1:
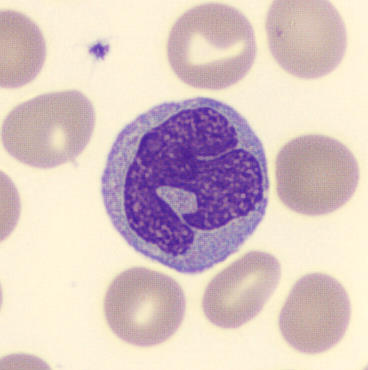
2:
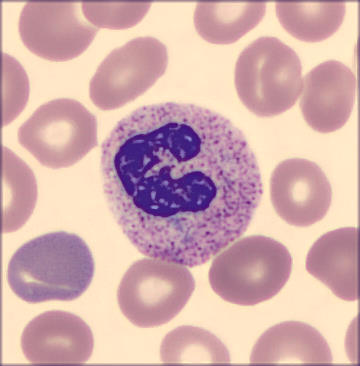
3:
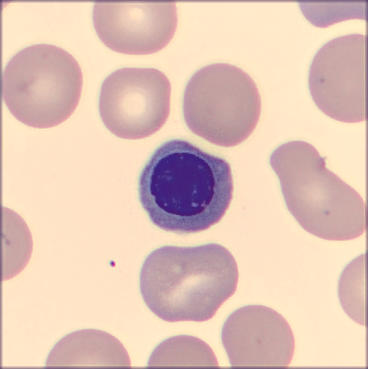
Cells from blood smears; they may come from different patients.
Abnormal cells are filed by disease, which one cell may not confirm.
1: monocyte
2: neutrophil
3: erythroblast